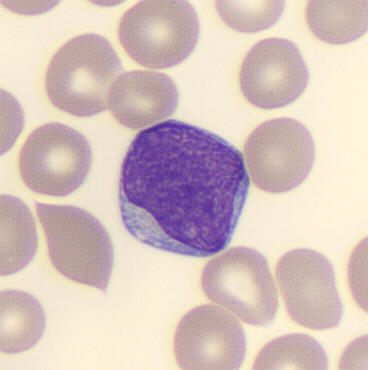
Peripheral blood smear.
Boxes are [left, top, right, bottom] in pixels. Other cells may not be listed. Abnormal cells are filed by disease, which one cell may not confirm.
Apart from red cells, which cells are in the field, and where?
Undifferentiated blast: [113, 118, 252, 260]